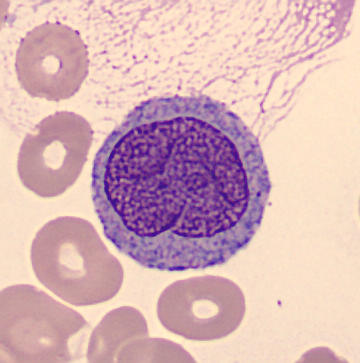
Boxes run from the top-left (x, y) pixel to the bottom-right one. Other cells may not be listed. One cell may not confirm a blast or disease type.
Stained blood film.
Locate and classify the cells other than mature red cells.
Monoblast: (87, 91) to (274, 274)